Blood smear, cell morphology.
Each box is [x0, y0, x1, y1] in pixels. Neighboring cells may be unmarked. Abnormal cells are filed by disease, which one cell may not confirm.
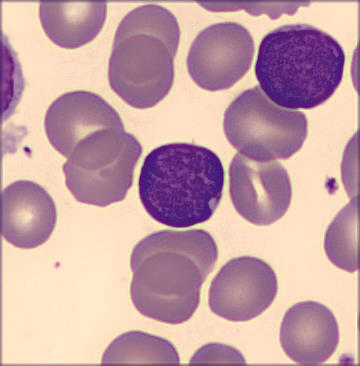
Follicular lymphoma cell: [137, 139, 225, 227]
Follicular lymphoma cell: [248, 10, 343, 105]